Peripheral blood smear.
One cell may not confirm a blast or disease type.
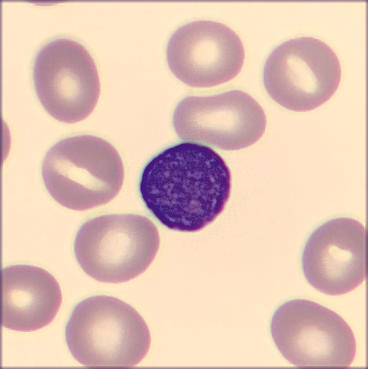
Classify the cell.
Lymphoblast.